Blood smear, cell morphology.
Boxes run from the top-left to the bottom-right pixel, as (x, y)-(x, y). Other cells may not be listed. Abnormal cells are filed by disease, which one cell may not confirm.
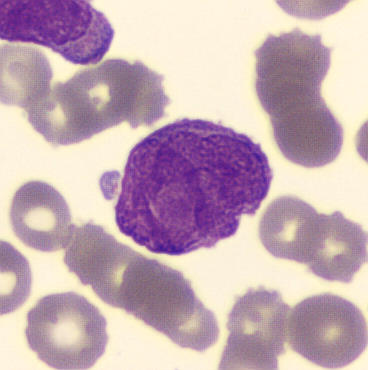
Acute promyelocytic leukemia (AML-M3) cell: (110, 117)-(273, 258)